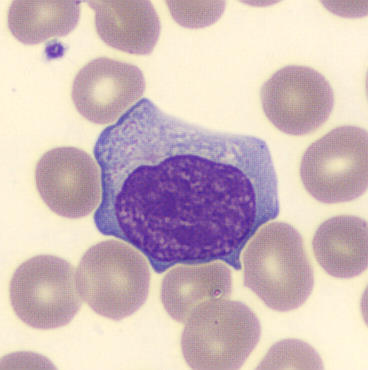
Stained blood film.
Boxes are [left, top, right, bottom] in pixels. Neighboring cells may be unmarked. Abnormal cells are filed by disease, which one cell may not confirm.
Hyperbasophilic/activated lymphocyte: [88, 100, 281, 276]